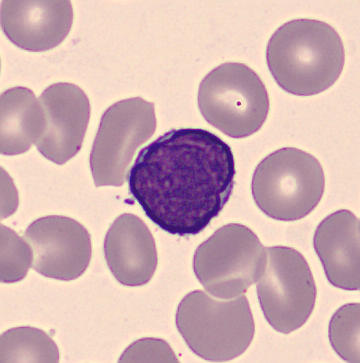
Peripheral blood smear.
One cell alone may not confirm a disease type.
Sézary cell.